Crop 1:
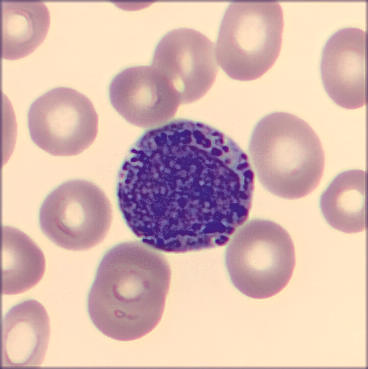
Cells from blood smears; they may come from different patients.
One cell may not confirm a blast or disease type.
Basophil.
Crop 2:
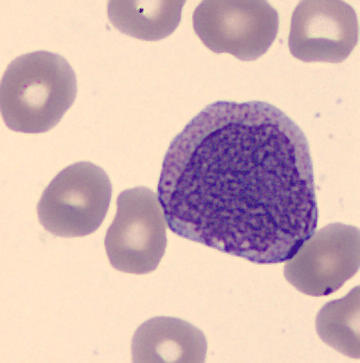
Acute promyelocytic leukemia (AML-M3) cell.
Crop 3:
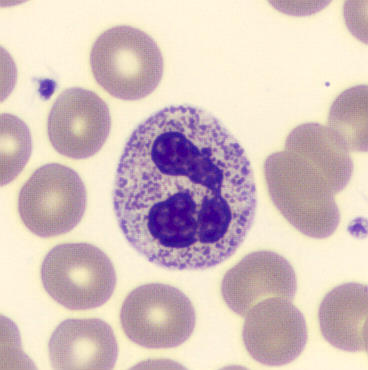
Neutrophil.
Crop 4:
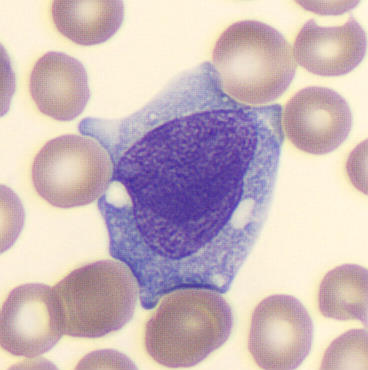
Monoblast.